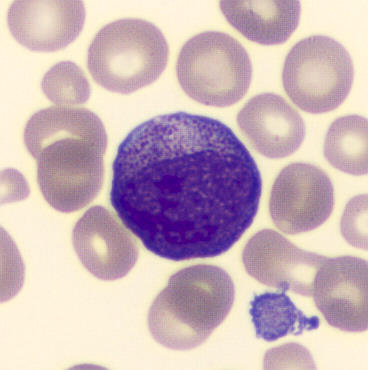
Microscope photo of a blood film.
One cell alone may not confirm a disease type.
This is a promyelocyte.